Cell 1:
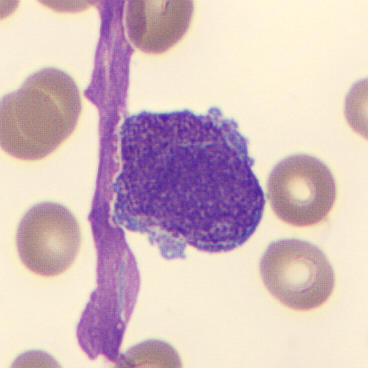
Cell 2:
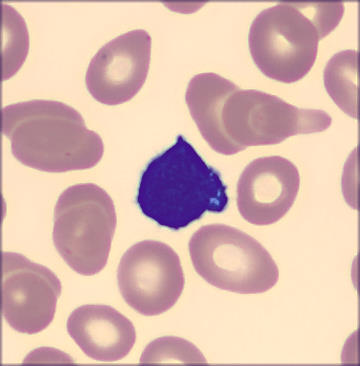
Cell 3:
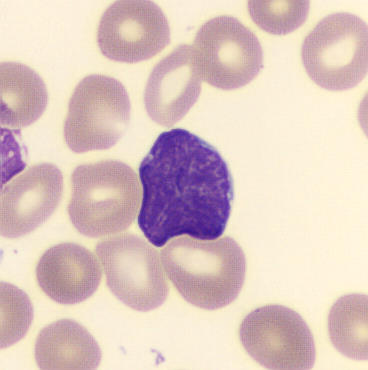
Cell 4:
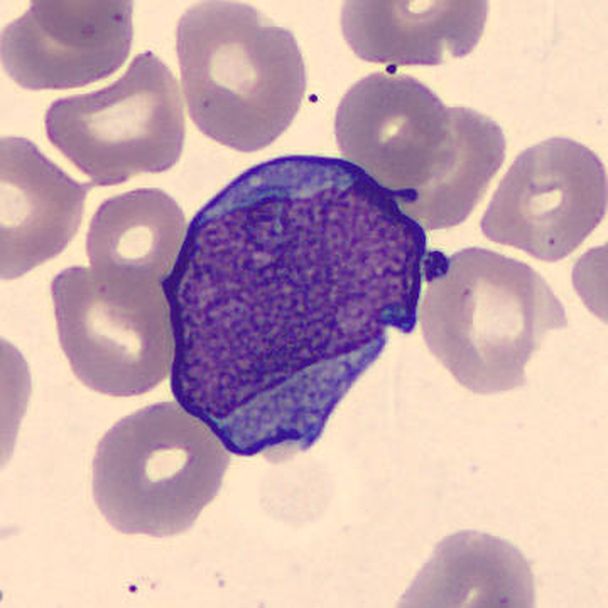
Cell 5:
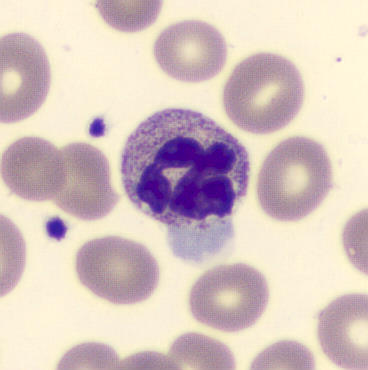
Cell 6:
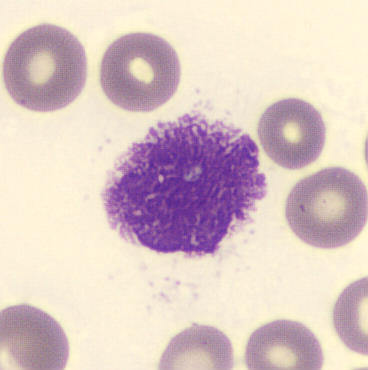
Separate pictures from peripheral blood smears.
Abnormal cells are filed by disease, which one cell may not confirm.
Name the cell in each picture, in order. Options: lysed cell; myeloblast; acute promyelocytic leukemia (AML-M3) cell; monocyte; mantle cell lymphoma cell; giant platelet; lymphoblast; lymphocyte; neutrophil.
Cell 1: acute promyelocytic leukemia (AML-M3) cell
Cell 2: lymphocyte
Cell 3: mantle cell lymphoma cell
Cell 4: myeloblast
Cell 5: neutrophil
Cell 6: lysed cell